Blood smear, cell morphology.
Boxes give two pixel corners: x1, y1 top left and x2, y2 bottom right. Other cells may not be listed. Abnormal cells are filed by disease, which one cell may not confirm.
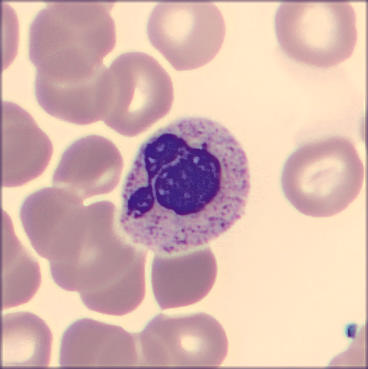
x1=120 y1=114 x2=252 y2=253: neutrophil